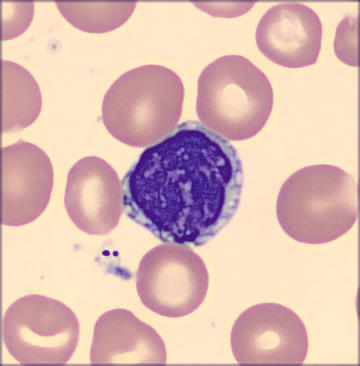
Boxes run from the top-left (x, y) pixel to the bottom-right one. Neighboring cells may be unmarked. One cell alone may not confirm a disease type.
Blood smear, cell morphology.
(121, 122) to (245, 247): follicular lymphoma cell